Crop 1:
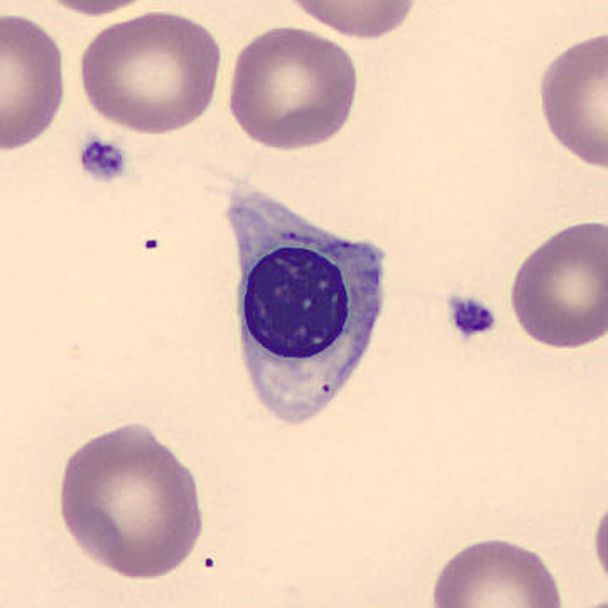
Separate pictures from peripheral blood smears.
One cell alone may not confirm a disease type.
Erythroblast.
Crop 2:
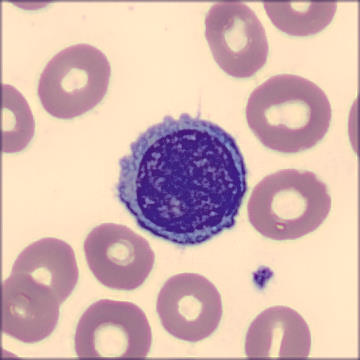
Mantle cell lymphoma cell.
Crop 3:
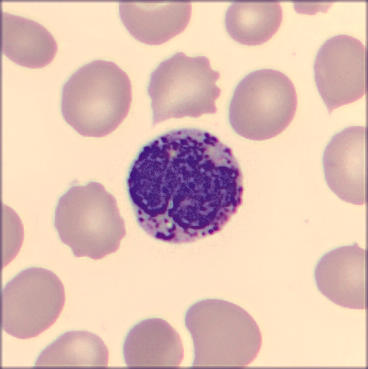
Basophil.
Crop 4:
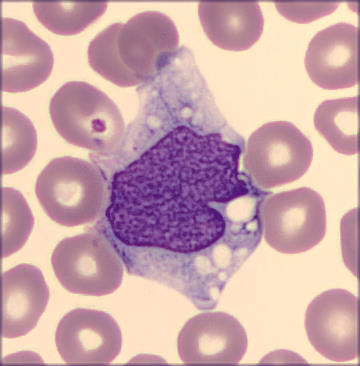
Monocyte.
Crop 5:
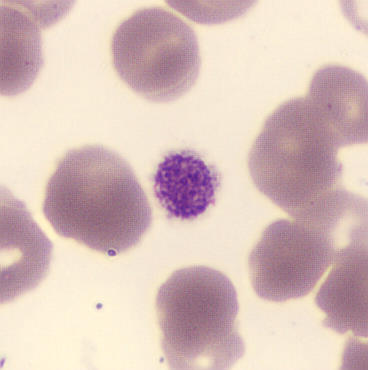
Giant platelet.
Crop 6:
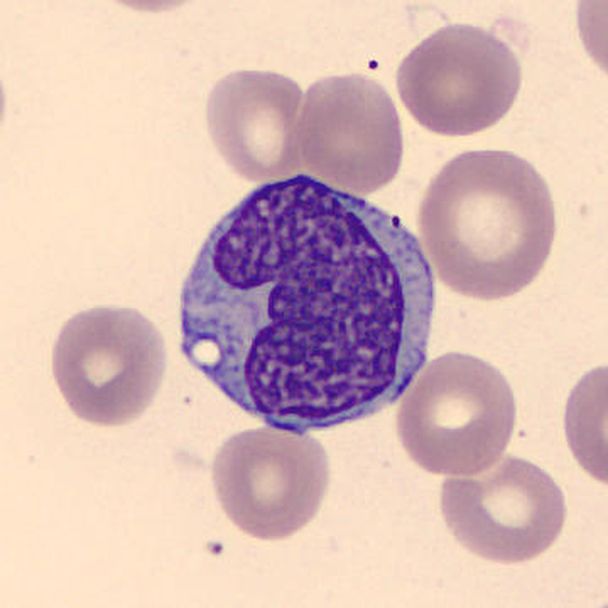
Monoblast.
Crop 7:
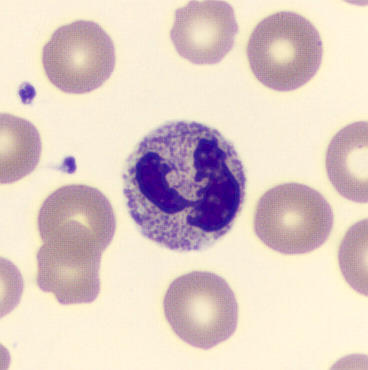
Neutrophil.
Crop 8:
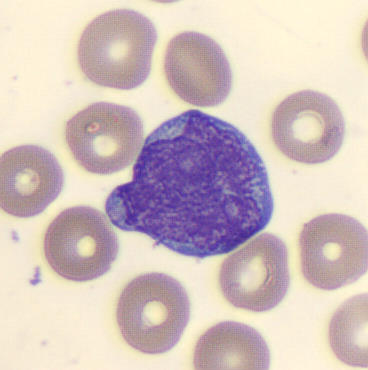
Myeloblast.